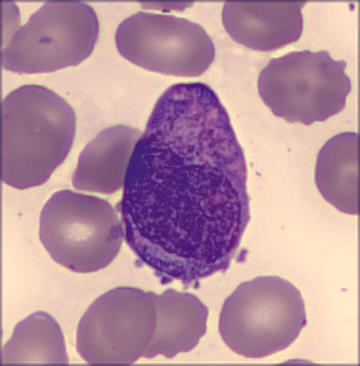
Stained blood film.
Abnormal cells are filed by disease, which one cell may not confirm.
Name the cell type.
This is an acute promyelocytic leukemia (AML-M3) cell.